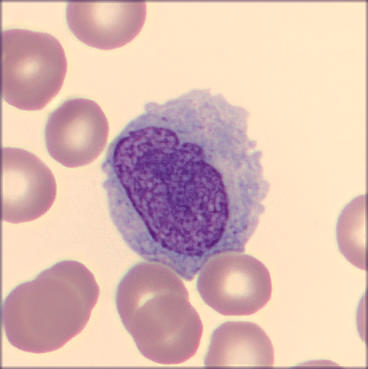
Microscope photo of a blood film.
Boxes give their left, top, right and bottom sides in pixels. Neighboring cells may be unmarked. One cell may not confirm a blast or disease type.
left=98, top=89, right=264, bottom=284: monocyte